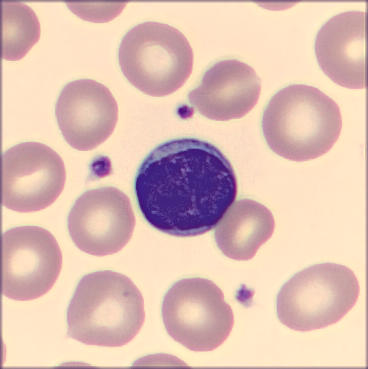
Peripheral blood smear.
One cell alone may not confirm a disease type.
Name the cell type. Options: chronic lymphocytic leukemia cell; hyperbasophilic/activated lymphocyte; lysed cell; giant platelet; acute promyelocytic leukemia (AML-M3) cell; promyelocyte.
Chronic lymphocytic leukemia cell.